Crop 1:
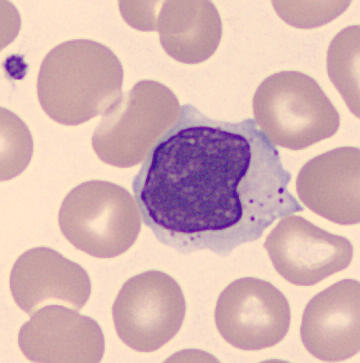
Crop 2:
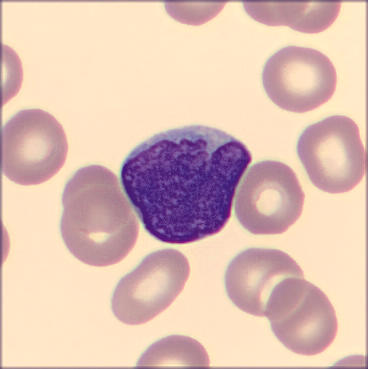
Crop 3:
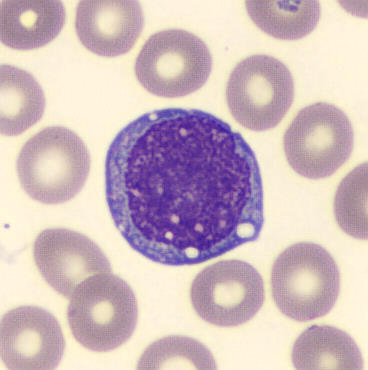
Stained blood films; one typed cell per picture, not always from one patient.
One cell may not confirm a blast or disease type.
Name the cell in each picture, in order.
Crop 1: large granular lymphocyte
Crop 2: lymphoblast
Crop 3: monocyte